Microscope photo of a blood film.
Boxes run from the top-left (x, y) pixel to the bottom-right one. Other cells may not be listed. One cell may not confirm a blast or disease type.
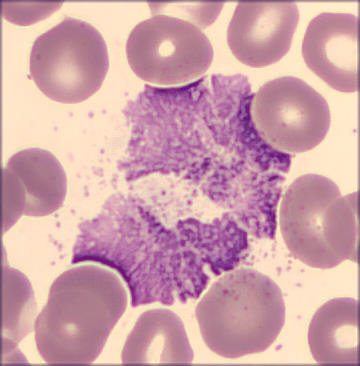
Lysed cell: (114, 68) to (287, 307)